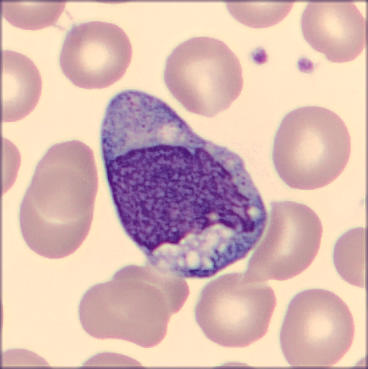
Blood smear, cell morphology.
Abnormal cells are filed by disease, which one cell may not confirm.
Monocyte.